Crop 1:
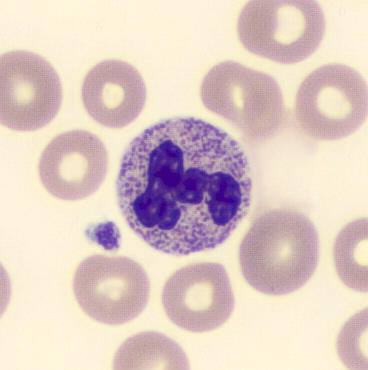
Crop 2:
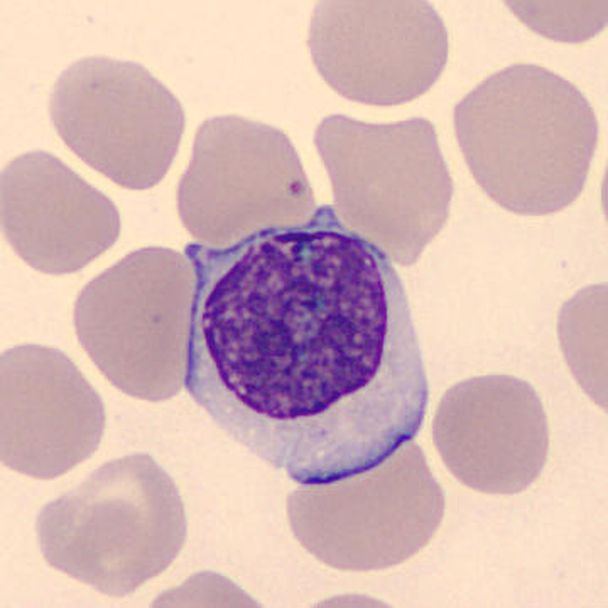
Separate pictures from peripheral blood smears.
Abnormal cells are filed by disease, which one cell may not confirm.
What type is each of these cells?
Crop 1: neutrophil
Crop 2: marginal zone lymphoma cell